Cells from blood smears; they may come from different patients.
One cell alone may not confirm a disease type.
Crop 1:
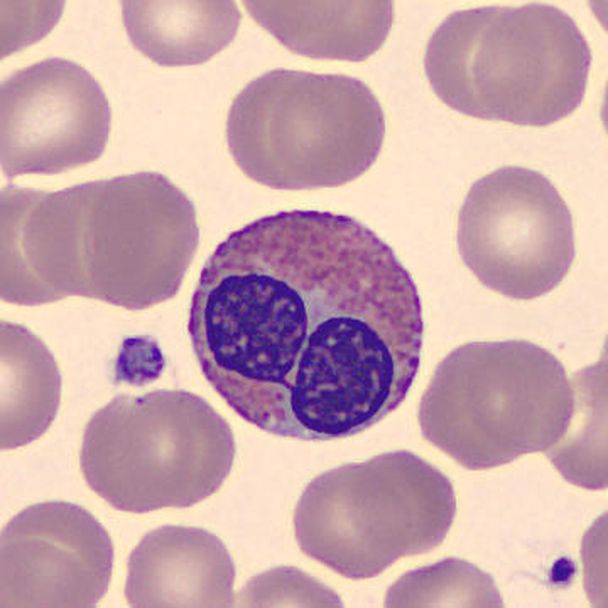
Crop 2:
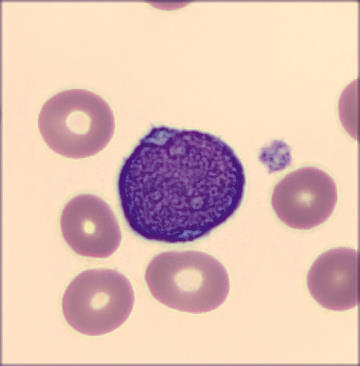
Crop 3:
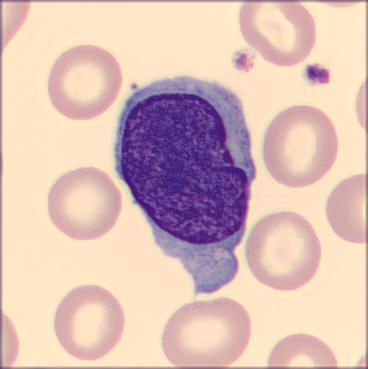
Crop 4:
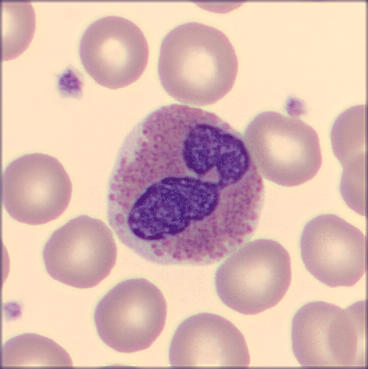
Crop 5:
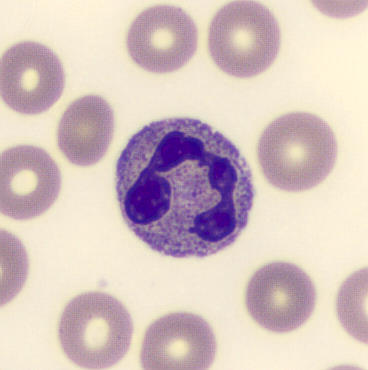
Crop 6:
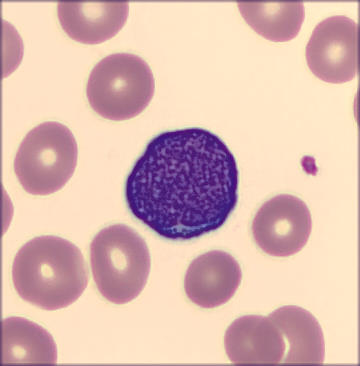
Crop 1: eosinophil
Crop 2: lymphoblast
Crop 3: Sézary cell
Crop 4: eosinophil
Crop 5: neutrophil
Crop 6: lymphoblast